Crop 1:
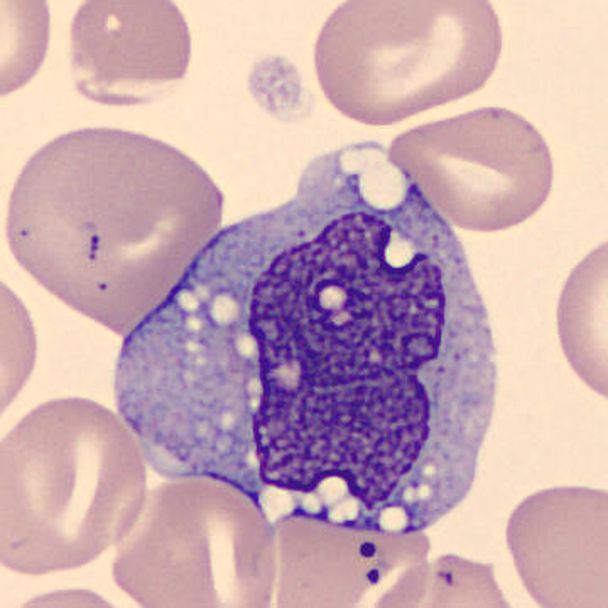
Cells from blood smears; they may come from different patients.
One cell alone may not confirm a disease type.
Monocyte.
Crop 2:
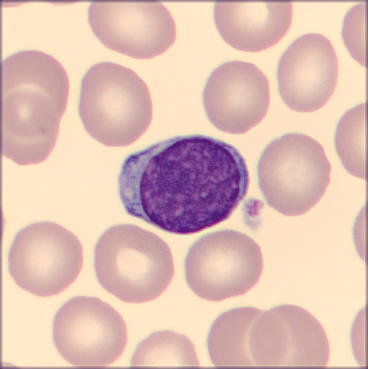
Lymphocyte.